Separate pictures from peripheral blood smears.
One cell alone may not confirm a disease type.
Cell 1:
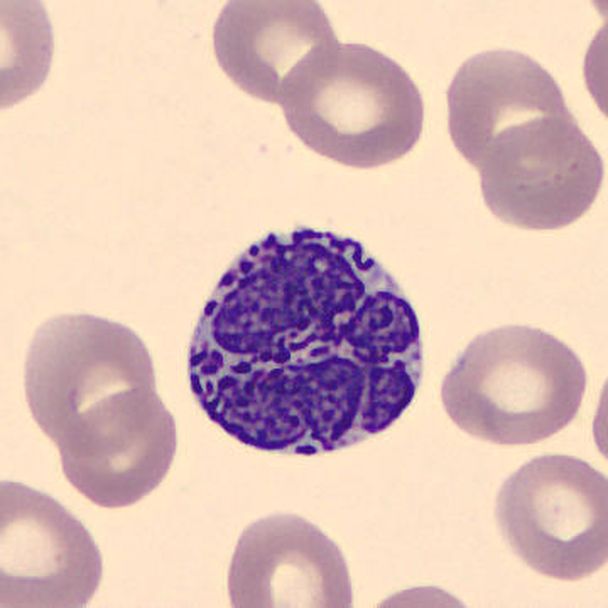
Basophil.
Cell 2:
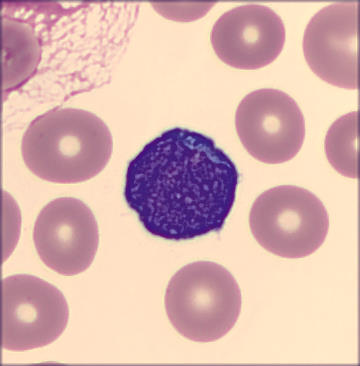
Lymphoblast.